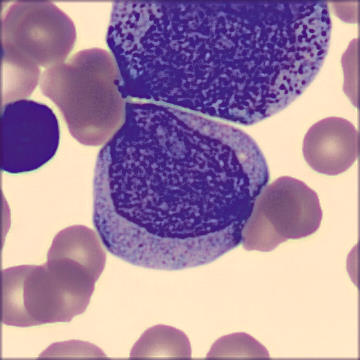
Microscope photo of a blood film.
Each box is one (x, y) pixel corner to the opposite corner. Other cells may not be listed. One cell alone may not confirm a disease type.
(91, 101) to (268, 271): acute promyelocytic leukemia (AML-M3) cell
(125, 0) to (305, 109): acute promyelocytic leukemia (AML-M3) cell